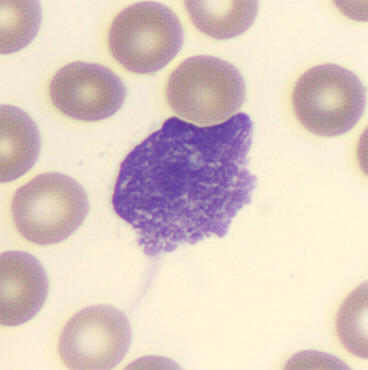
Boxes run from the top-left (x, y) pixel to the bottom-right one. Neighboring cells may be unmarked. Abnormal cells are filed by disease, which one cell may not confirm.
Microscope photo of a blood film.
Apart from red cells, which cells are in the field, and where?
Lysed cell: (108, 106) to (262, 257)